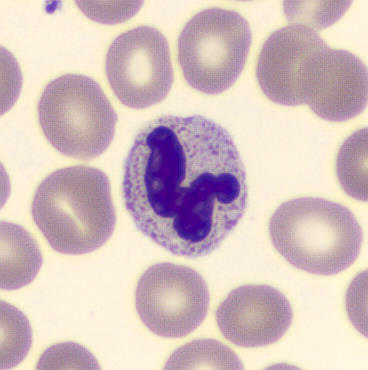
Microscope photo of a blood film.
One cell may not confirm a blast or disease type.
Cell type: neutrophil.